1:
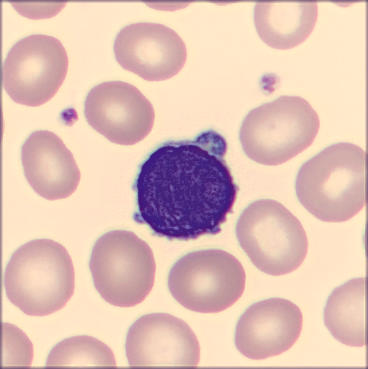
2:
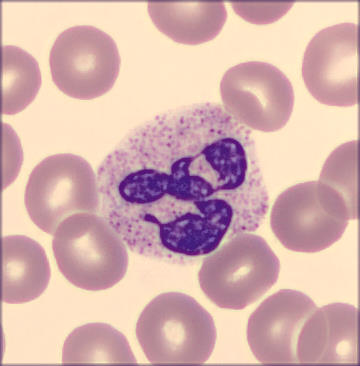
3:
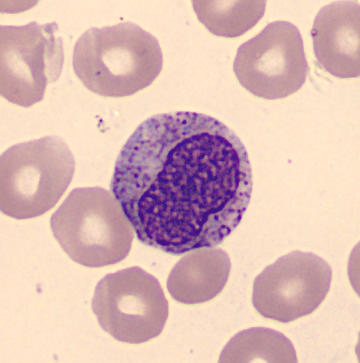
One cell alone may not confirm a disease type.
Stained blood films; one typed cell per picture, not always from one patient.
1: Sézary cell
2: neutrophil
3: myelocyte